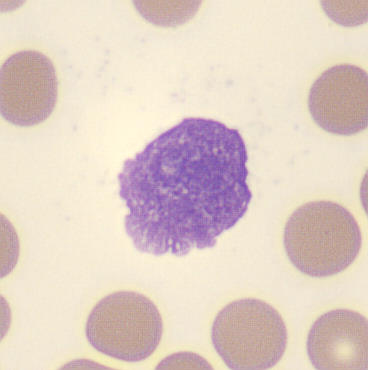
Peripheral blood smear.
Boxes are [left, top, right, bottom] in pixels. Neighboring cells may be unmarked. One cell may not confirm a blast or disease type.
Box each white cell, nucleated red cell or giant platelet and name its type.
Lysed cell: [115, 114, 256, 259]